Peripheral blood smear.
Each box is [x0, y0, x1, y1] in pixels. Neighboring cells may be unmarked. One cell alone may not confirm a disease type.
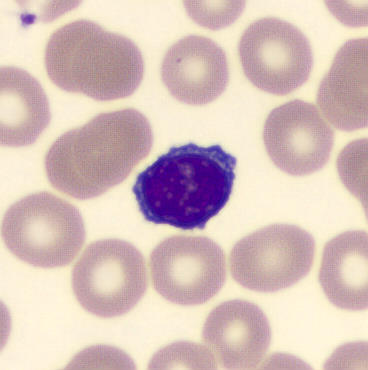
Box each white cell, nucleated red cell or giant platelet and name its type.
Lymphocyte: [132, 137, 240, 231]